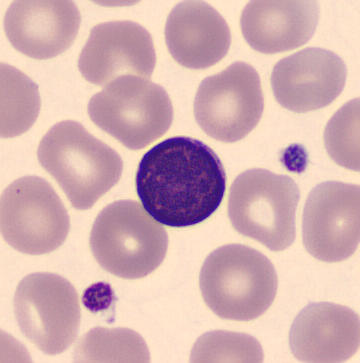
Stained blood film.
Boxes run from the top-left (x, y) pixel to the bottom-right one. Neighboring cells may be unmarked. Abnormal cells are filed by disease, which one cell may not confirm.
(134, 134) to (225, 227): chronic lymphocytic leukemia cell